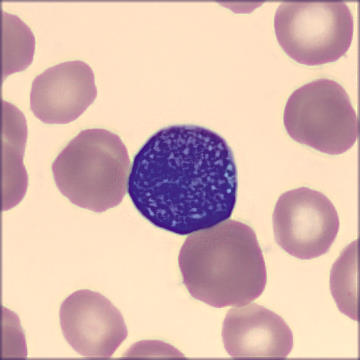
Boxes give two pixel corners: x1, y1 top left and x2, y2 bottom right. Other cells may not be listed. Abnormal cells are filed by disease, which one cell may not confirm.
Microscope photo of a blood film.
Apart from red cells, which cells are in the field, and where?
Undifferentiated blast: x1=127 y1=120 x2=240 y2=236